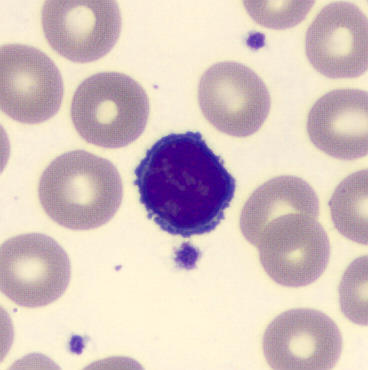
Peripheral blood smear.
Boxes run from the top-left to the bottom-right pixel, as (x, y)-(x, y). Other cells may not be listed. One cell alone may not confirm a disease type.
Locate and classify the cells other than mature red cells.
Lymphocyte: (134, 128)-(236, 237)